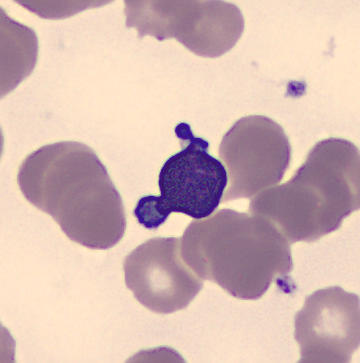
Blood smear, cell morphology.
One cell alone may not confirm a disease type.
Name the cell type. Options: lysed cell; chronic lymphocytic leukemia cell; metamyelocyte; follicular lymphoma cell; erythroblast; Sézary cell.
Sézary cell.